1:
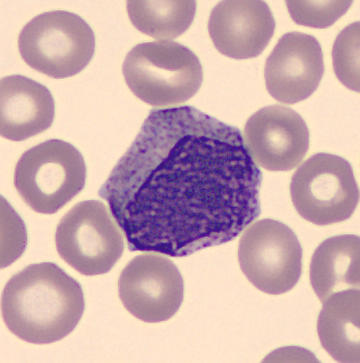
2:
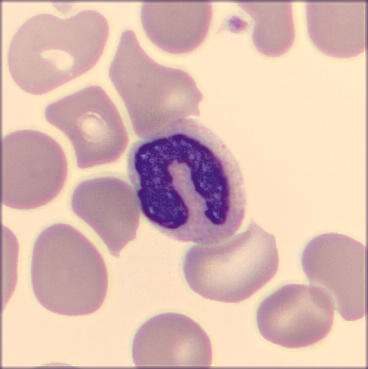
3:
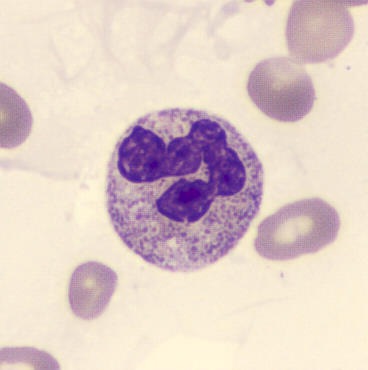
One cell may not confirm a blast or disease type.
Stained blood films; one typed cell per picture, not always from one patient.
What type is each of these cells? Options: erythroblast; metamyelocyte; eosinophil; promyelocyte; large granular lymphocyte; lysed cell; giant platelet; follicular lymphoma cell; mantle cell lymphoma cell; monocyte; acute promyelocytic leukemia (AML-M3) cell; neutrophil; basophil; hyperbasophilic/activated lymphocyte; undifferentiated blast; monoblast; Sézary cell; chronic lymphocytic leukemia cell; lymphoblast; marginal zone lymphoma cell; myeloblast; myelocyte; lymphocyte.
1: myelocyte
2: neutrophil
3: neutrophil